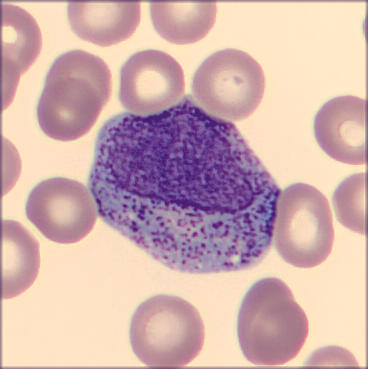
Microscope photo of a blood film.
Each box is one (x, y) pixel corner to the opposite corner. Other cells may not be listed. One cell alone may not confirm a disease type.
Promyelocyte: (86, 96) to (280, 277)